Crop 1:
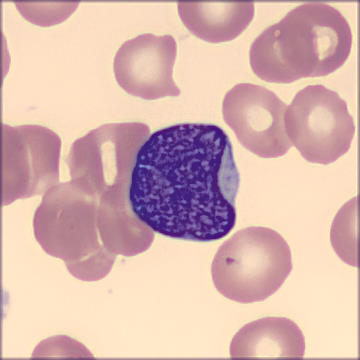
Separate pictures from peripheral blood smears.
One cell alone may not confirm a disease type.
Undifferentiated blast.
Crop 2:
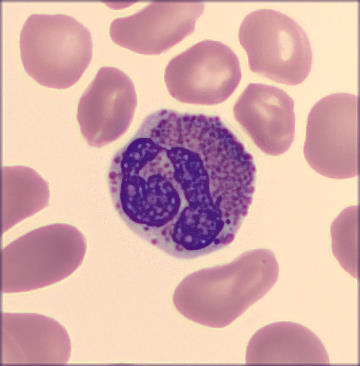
Eosinophil.